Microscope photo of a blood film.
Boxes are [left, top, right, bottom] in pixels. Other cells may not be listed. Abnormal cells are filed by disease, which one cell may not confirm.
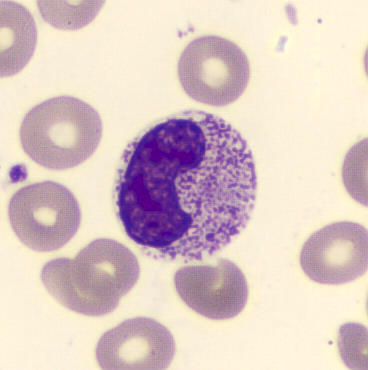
[113, 108, 260, 263]: metamyelocyte